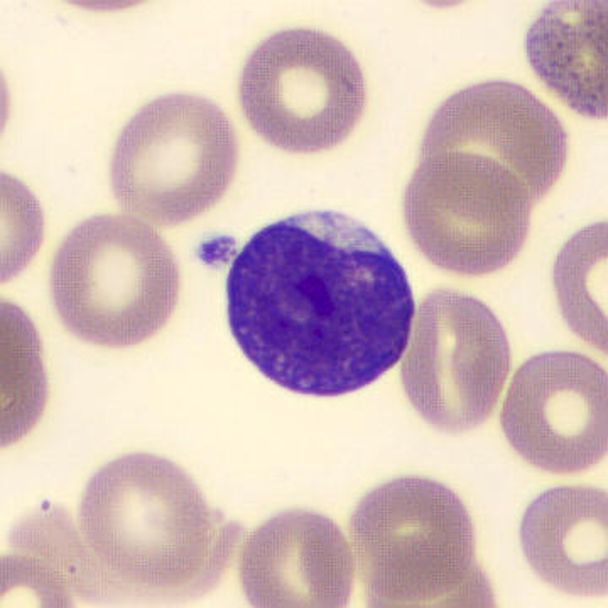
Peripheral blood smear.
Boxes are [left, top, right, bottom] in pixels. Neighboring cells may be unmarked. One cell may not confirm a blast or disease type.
Undifferentiated blast: [222, 202, 419, 401]